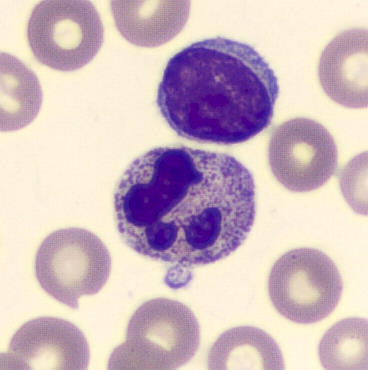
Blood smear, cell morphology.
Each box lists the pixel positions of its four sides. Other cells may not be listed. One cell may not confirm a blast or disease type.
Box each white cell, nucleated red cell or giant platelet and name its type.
Neutrophil: left=112, top=141, right=259, bottom=269
Lymphocyte: left=155, top=31, right=281, bottom=147